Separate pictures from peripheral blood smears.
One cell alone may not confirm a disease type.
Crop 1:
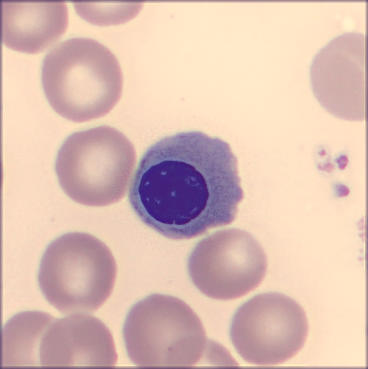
Erythroblast.
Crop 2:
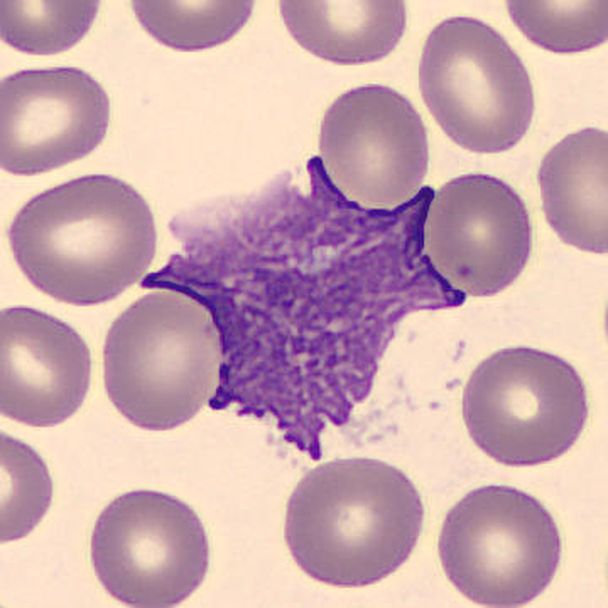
Lysed cell.